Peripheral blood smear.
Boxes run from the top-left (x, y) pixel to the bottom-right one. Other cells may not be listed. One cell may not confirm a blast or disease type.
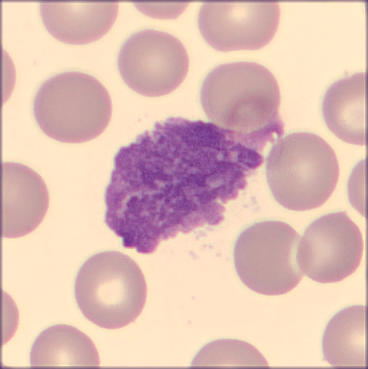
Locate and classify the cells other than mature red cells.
Lysed cell: (101, 115) to (261, 255)